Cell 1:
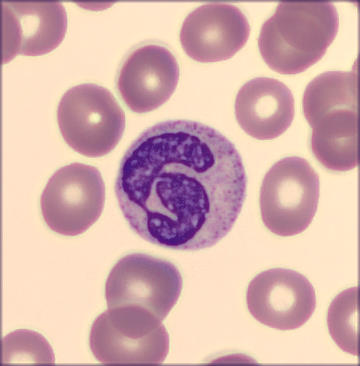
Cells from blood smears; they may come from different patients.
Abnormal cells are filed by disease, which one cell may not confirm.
Neutrophil.
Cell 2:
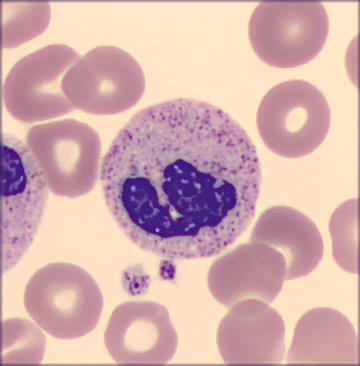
Neutrophil.